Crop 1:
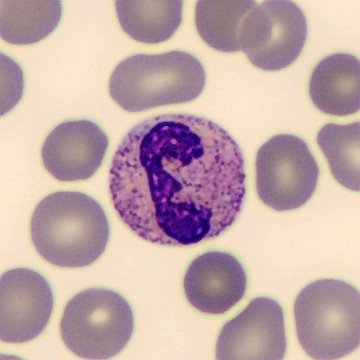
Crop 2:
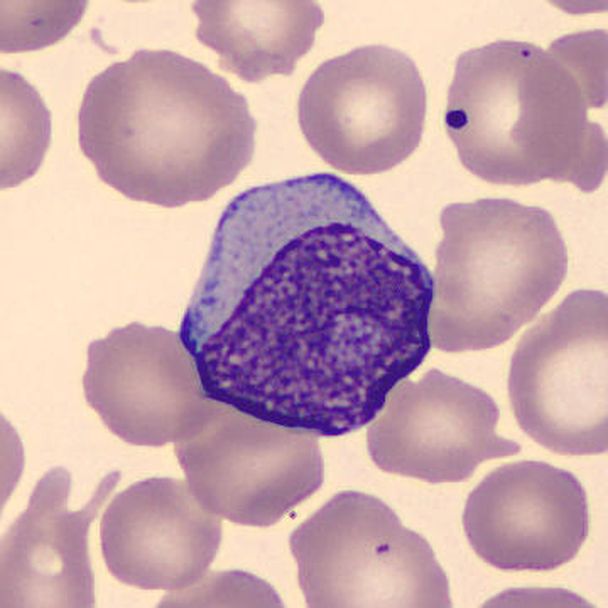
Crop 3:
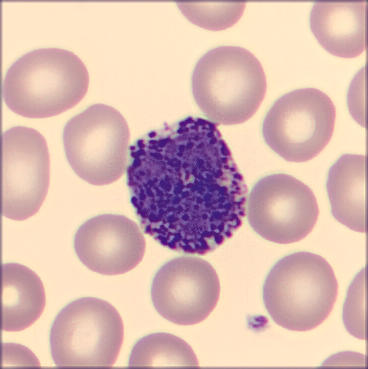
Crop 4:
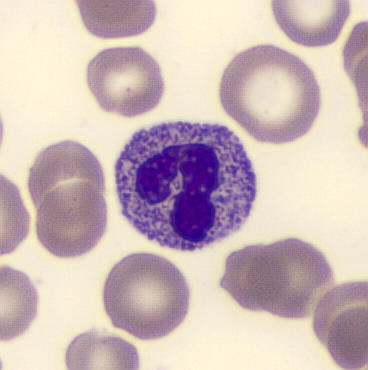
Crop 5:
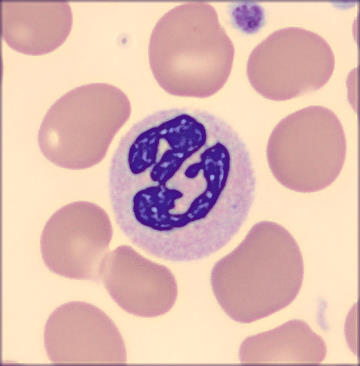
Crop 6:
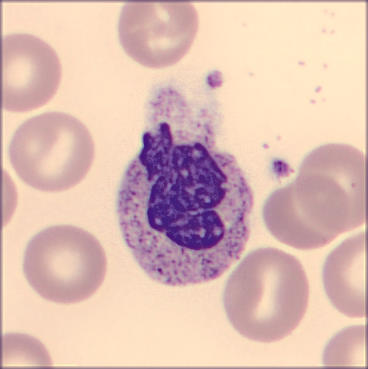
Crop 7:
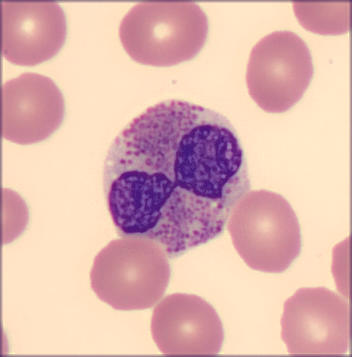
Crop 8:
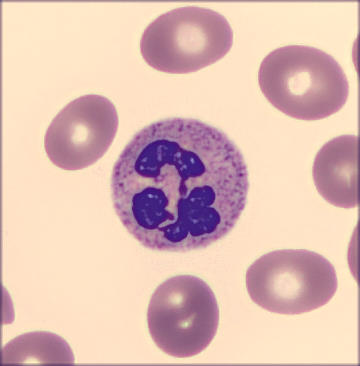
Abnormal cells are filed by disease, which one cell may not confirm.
Separate pictures from peripheral blood smears.
Crop 1: neutrophil
Crop 2: myeloblast
Crop 3: basophil
Crop 4: neutrophil
Crop 5: neutrophil
Crop 6: neutrophil
Crop 7: eosinophil
Crop 8: neutrophil